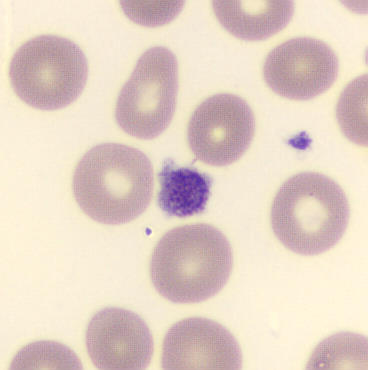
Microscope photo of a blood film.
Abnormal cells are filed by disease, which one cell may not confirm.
Cell type: giant platelet.